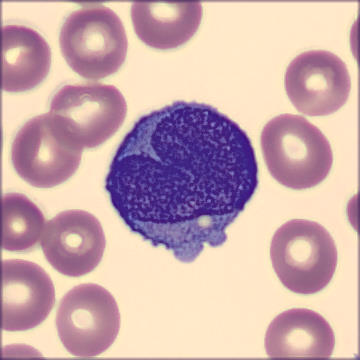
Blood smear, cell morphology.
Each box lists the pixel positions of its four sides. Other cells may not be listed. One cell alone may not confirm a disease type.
left=103, top=99, right=260, bottom=263: acute promyelocytic leukemia (AML-M3) cell